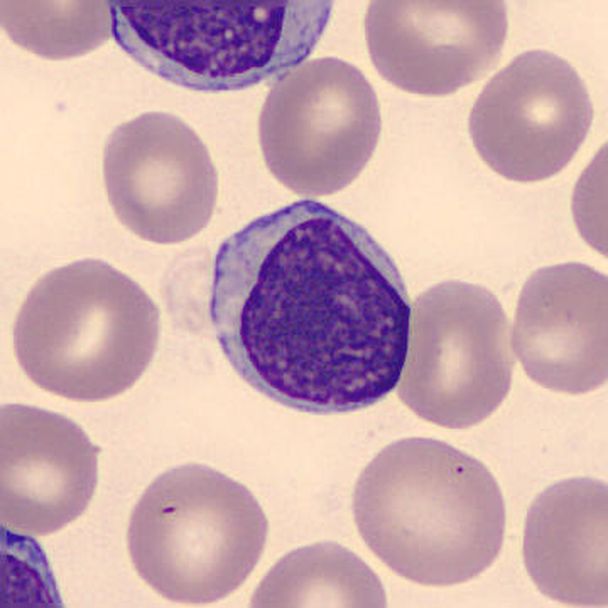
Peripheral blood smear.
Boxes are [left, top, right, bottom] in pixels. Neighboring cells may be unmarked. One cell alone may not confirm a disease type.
[0, 508, 77, 607]: marginal zone lymphoma cell
[209, 196, 412, 416]: marginal zone lymphoma cell